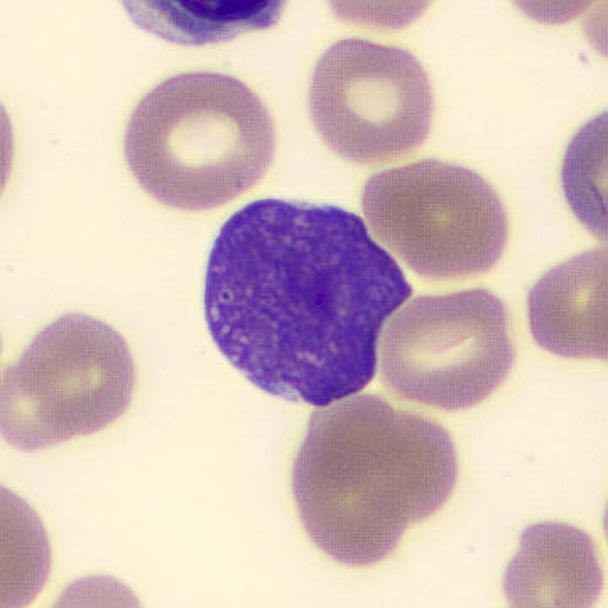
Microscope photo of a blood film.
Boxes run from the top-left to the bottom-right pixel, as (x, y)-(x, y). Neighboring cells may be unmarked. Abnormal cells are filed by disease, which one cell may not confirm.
Myeloblast: (201, 191)-(407, 411)